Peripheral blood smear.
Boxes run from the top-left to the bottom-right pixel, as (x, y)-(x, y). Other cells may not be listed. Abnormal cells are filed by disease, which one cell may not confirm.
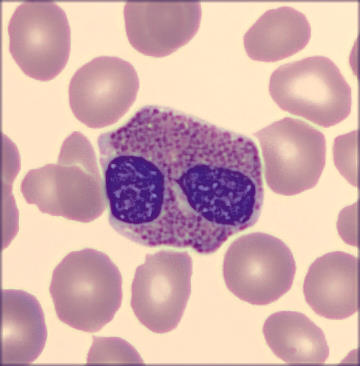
Eosinophil: (98, 102)-(266, 255)